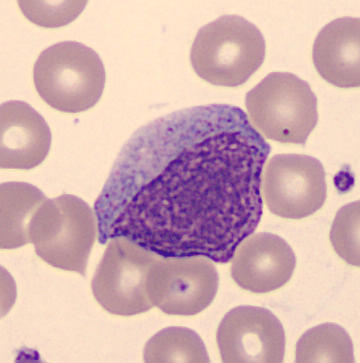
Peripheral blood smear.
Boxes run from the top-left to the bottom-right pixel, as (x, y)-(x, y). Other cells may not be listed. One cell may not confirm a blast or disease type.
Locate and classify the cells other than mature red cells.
Monocyte: (92, 102)-(271, 266)